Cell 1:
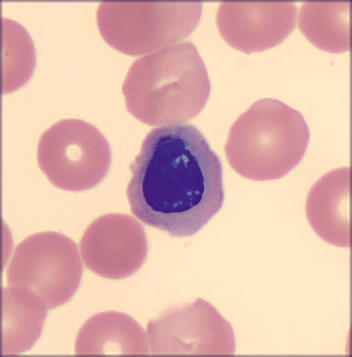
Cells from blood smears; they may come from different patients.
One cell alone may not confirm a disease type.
Erythroblast.
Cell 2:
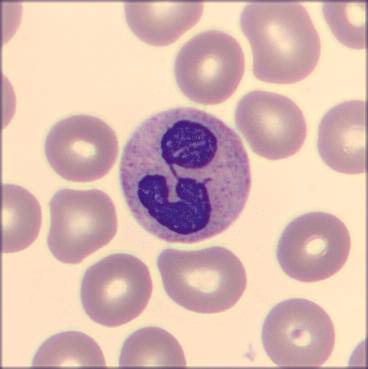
Neutrophil.